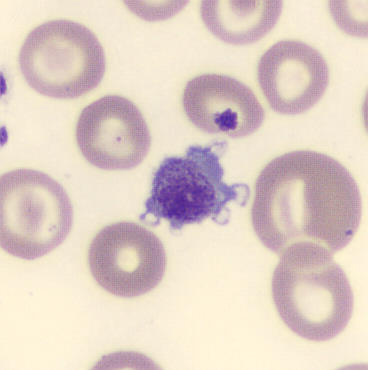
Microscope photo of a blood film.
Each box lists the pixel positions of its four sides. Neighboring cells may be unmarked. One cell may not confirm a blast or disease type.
Giant platelet: left=144, top=140, right=234, bottom=229